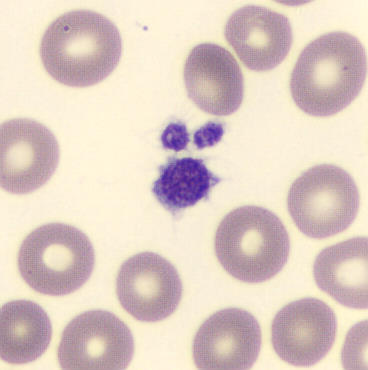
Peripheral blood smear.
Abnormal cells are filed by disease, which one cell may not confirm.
Cell type: giant platelet.